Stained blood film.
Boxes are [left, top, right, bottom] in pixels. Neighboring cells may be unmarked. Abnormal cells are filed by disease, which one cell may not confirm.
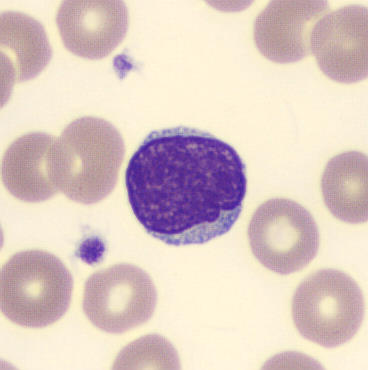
Marginal zone lymphoma cell: [124, 123, 249, 248]